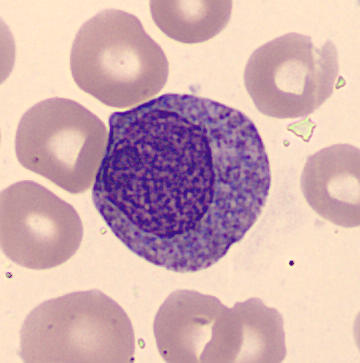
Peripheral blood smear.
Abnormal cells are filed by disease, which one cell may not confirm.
The cell is a promyelocyte.